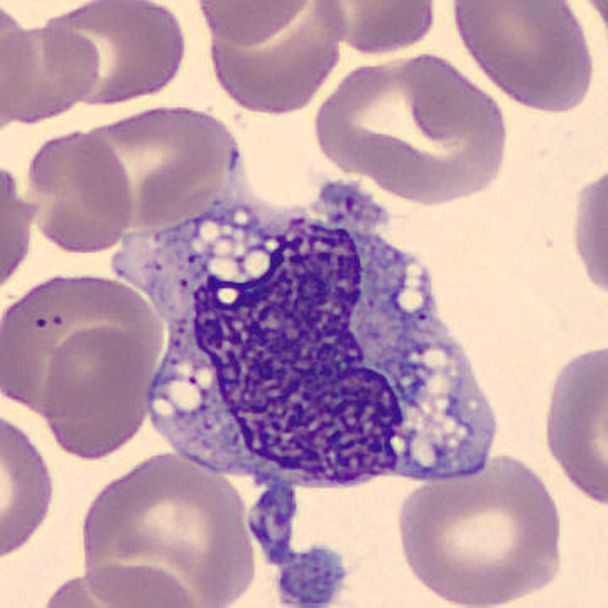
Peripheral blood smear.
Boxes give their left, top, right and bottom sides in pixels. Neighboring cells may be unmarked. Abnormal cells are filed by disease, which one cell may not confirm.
Monocyte: left=120, top=178, right=497, bottom=486